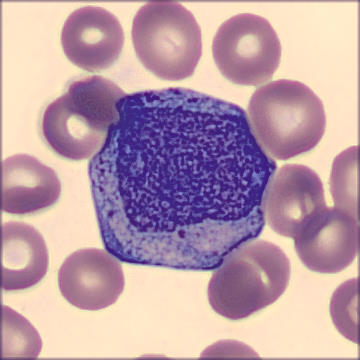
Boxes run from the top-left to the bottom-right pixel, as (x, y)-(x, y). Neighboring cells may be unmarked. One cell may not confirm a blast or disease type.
Microscope photo of a blood film.
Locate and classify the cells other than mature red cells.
Acute promyelocytic leukemia (AML-M3) cell: (85, 82)-(276, 271)